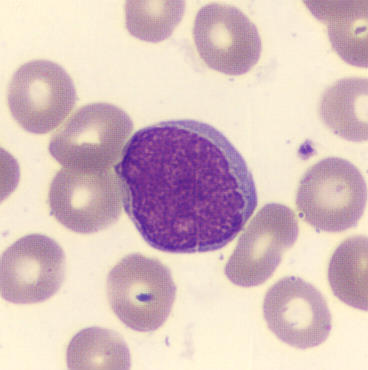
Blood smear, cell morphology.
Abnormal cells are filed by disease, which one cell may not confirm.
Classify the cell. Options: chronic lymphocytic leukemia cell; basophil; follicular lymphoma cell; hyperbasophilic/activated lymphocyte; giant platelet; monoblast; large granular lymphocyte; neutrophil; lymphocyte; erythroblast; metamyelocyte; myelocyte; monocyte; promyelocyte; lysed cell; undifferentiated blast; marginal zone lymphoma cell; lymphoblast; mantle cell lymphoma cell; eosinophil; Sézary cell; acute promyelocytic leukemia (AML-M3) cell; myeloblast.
The cell is a myeloblast.